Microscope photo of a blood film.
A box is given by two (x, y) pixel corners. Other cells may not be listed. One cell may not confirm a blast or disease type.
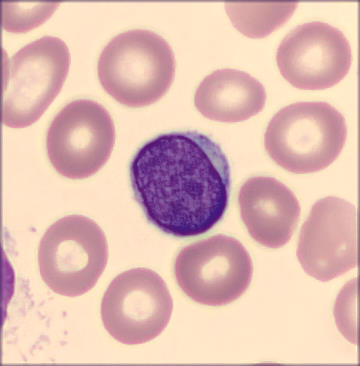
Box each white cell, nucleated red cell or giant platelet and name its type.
Chronic lymphocytic leukemia cell: (129, 127)-(231, 238)